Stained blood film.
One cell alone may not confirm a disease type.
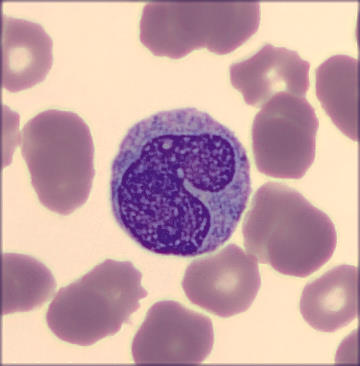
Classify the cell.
The cell is a monocyte.